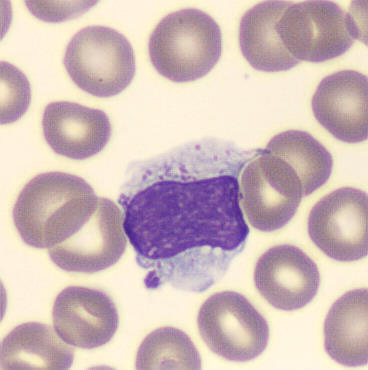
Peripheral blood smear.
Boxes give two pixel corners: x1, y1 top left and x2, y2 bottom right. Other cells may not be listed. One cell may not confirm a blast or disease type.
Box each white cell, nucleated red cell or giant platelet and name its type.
Large granular lymphocyte: x1=114 y1=136 x2=256 y2=295